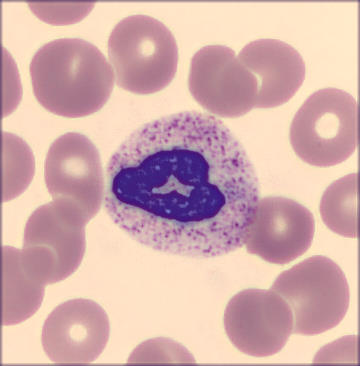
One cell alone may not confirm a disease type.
Stained blood film.
Neutrophil.